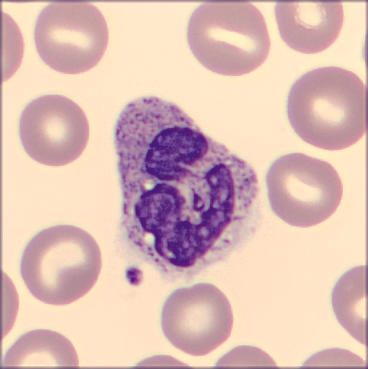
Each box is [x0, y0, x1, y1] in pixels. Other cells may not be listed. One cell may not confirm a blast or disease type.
Microscope photo of a blood film.
[112, 98, 258, 282]: neutrophil